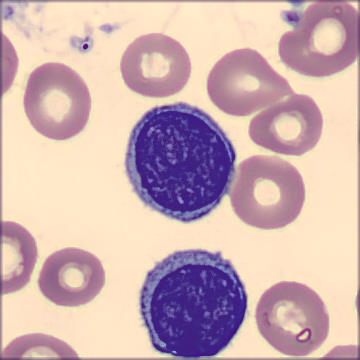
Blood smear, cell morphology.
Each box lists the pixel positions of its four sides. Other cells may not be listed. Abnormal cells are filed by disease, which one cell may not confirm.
left=123, top=101, right=238, bottom=224: lymphocyte
left=138, top=243, right=249, bottom=357: lymphocyte